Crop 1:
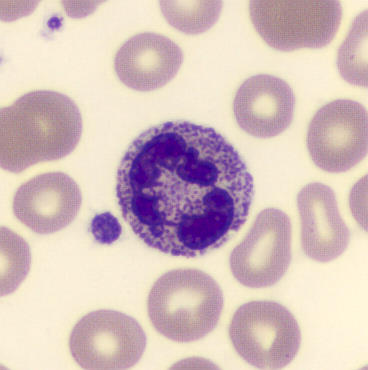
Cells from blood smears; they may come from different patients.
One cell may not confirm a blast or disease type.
Neutrophil.
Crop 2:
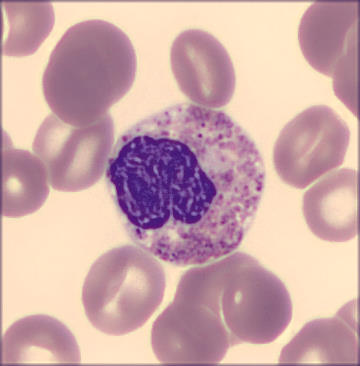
Eosinophil.